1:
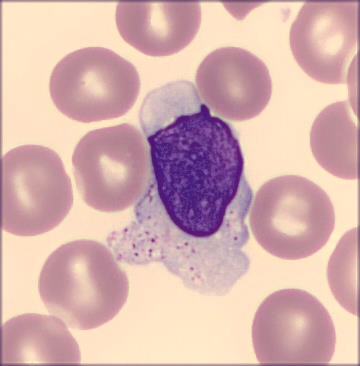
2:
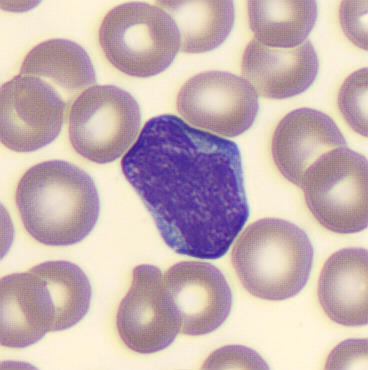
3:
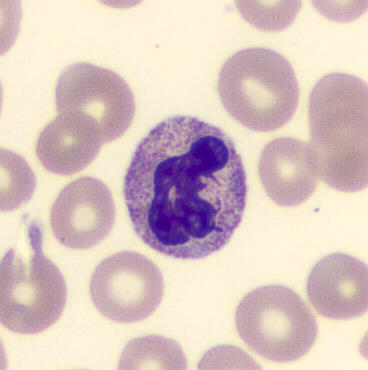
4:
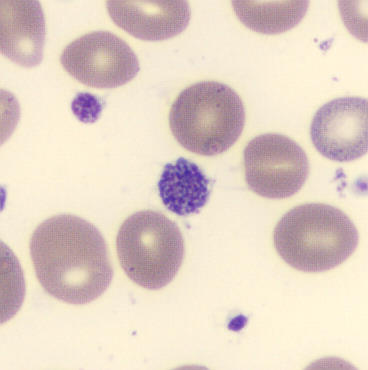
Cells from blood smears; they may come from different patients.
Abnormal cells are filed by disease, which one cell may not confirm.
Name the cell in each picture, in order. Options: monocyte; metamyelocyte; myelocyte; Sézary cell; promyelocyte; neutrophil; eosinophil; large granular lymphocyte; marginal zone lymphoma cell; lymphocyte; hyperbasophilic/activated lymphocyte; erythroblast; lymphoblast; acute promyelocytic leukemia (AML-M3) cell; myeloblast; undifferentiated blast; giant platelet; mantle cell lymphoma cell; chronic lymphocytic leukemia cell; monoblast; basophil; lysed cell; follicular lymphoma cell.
1: large granular lymphocyte
2: lymphoblast
3: neutrophil
4: giant platelet